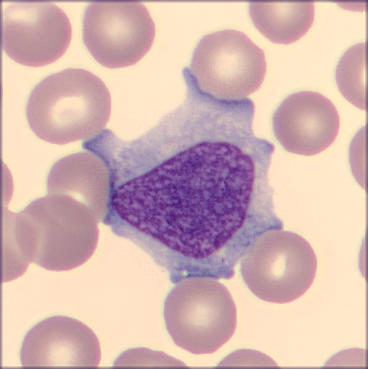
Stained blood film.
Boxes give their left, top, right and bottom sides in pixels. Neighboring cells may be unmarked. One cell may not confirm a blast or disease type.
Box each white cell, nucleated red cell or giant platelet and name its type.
Hyperbasophilic/activated lymphocyte: left=102, top=101, right=277, bottom=283